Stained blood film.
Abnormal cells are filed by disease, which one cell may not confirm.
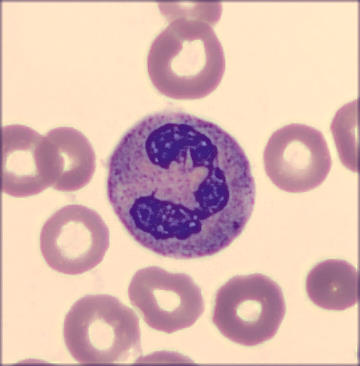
Classified as a neutrophil.